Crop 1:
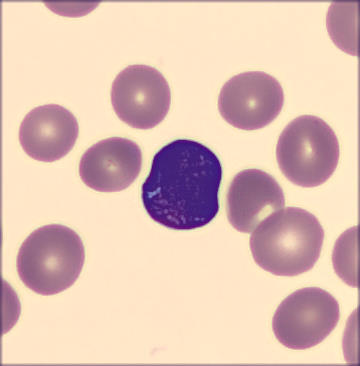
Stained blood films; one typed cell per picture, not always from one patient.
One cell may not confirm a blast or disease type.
Follicular lymphoma cell.
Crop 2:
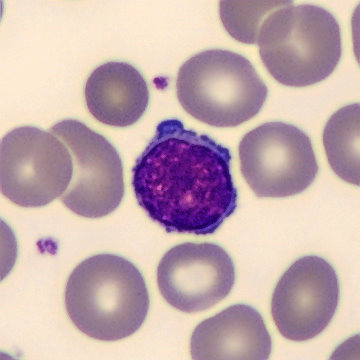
Lymphocyte.
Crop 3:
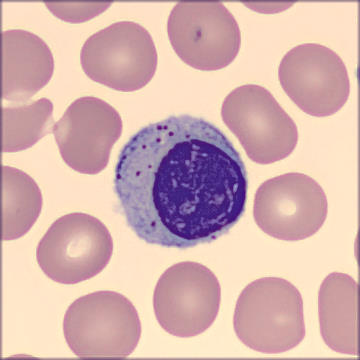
Large granular lymphocyte.
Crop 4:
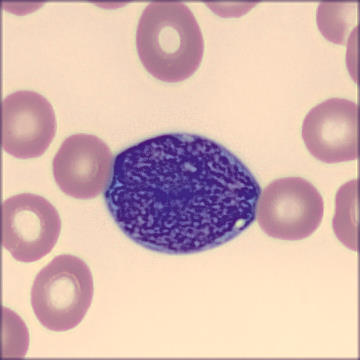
Undifferentiated blast.